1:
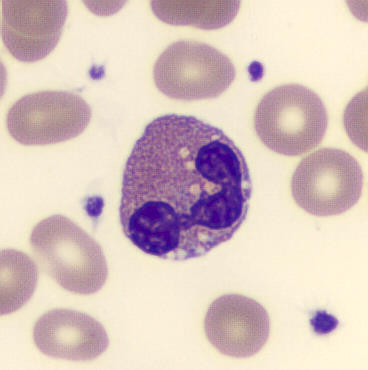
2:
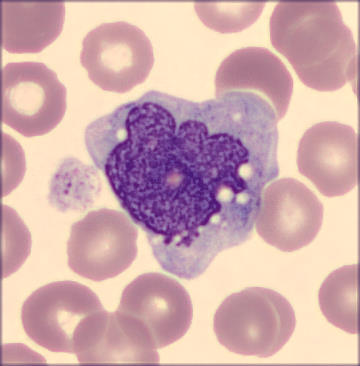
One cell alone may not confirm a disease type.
Stained blood films; one typed cell per picture, not always from one patient.
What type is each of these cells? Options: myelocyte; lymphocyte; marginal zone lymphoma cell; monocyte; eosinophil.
1: eosinophil
2: monocyte